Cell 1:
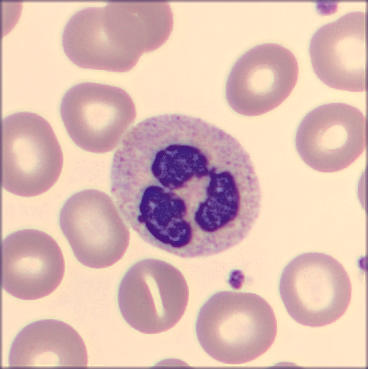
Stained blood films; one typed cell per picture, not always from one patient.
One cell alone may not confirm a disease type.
Neutrophil.
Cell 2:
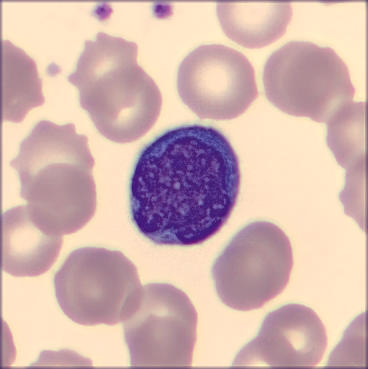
Hyperbasophilic/activated lymphocyte.
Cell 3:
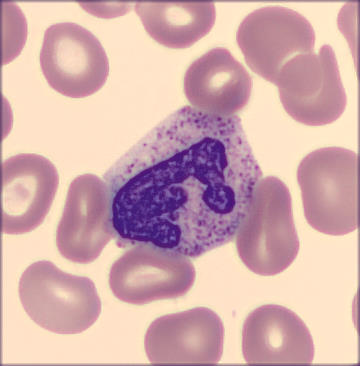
Neutrophil.
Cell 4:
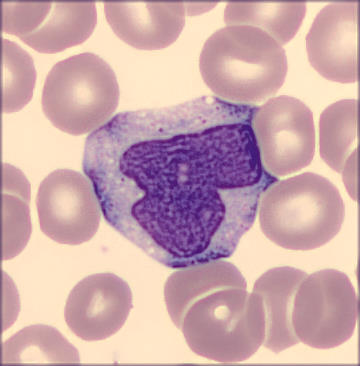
Monocyte.
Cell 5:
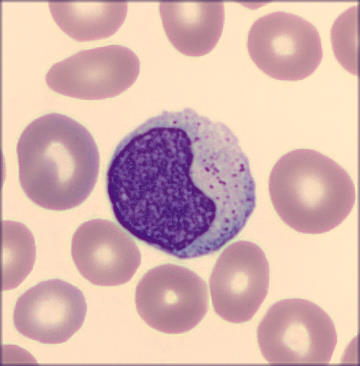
Large granular lymphocyte.
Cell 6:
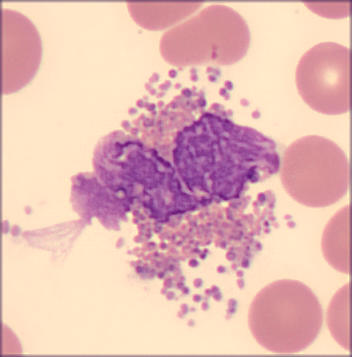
Eosinophil.